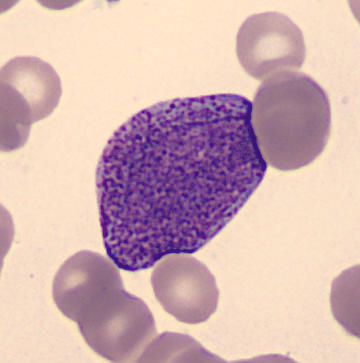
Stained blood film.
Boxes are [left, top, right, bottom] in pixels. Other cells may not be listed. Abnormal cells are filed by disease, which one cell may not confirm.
Promyelocyte: [92, 93, 264, 275]